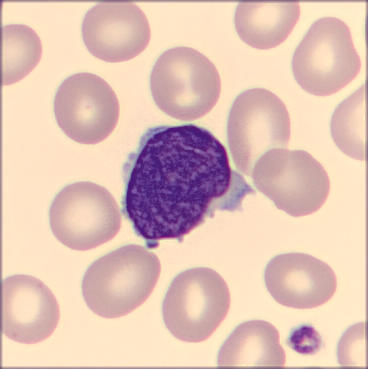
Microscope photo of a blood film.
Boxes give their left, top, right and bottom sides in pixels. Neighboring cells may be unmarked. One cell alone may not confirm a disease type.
Sézary cell: left=121, top=122, right=238, bottom=244